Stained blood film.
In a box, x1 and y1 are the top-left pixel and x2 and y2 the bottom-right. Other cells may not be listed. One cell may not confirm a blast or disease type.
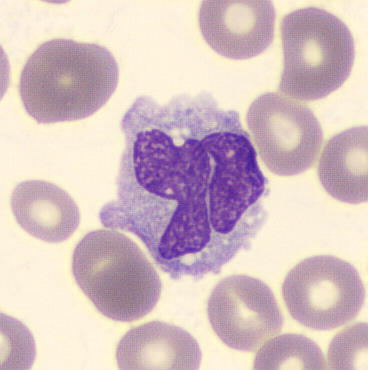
x1=95 y1=91 x2=271 y2=281: monocyte